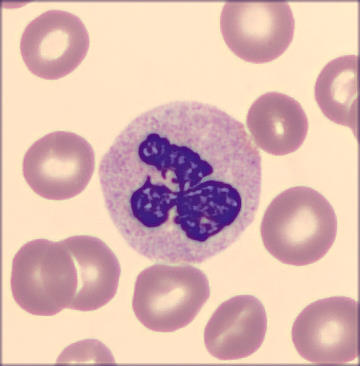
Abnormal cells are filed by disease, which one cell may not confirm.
Peripheral blood smear.
The cell is a neutrophil.